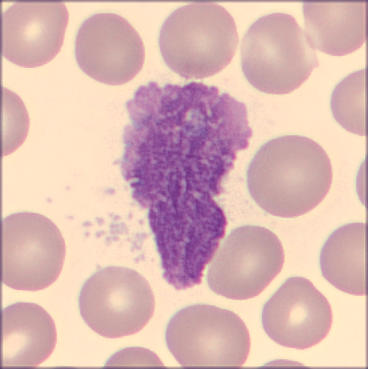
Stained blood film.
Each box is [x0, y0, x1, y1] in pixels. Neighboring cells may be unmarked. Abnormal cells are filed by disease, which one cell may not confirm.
Lysed cell: [119, 79, 250, 292]